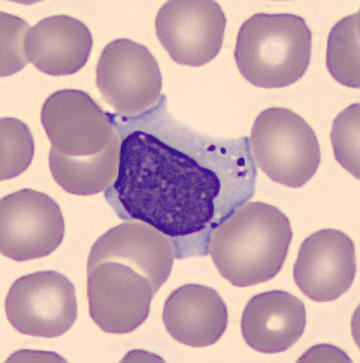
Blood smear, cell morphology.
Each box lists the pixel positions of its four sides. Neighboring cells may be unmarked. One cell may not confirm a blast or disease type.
Large granular lymphocyte: left=102, top=98, right=251, bottom=261